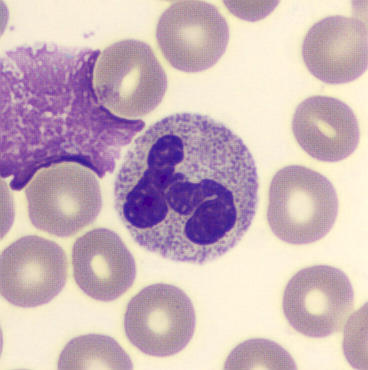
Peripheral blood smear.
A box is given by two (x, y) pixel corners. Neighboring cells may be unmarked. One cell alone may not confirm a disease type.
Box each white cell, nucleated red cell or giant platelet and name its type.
Neutrophil: (112, 109)-(263, 268)